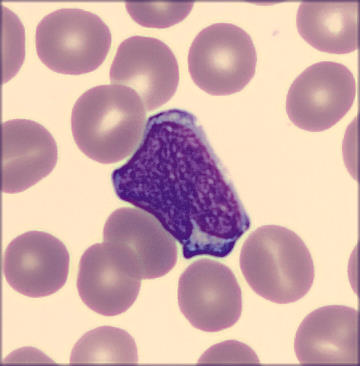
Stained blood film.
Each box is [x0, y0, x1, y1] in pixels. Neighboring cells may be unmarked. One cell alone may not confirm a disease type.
[111, 108, 250, 260]: follicular lymphoma cell